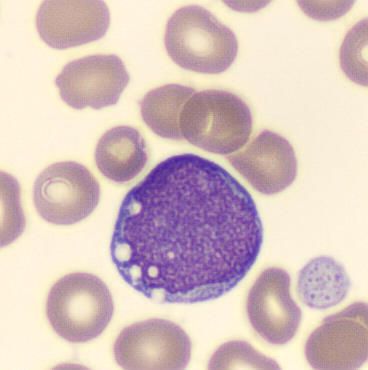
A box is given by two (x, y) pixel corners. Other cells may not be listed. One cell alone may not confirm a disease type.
Stained blood film.
(106, 151)-(268, 307): undifferentiated blast